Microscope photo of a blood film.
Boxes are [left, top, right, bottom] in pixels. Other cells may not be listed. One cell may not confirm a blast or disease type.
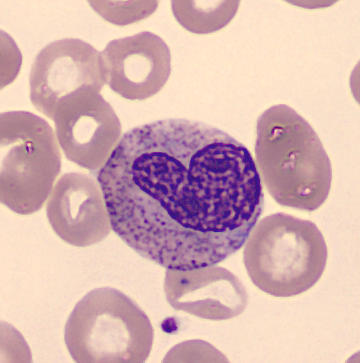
Metamyelocyte: [96, 115, 265, 272]